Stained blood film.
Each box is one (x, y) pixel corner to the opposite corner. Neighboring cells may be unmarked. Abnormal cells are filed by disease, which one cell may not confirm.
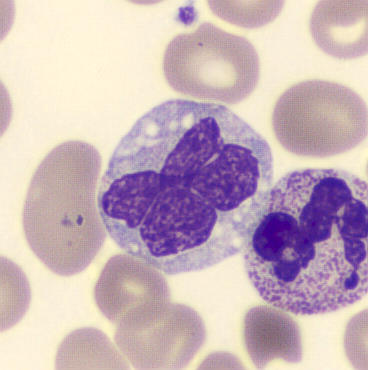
Monocyte: (93, 96) to (275, 276)
Neutrophil: (241, 163) to (368, 317)